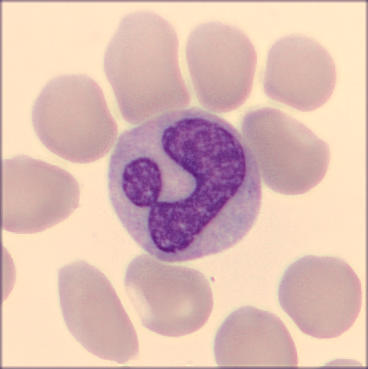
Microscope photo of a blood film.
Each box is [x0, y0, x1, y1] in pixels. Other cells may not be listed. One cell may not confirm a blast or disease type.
[105, 108, 260, 263]: monocyte